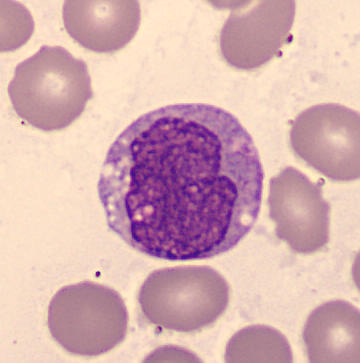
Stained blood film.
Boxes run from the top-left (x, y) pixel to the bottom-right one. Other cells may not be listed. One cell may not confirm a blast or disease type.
(94, 101) to (265, 263): monoblast